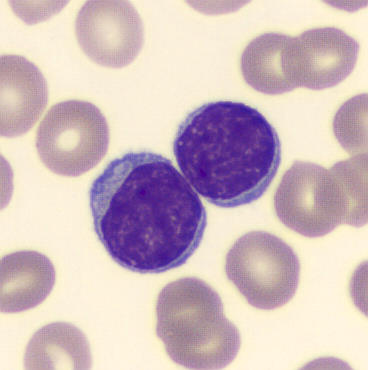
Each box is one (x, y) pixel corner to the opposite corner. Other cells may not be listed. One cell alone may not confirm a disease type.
Blood smear, cell morphology.
Marginal zone lymphoma cell: (88, 146) to (208, 277)
Marginal zone lymphoma cell: (171, 97) to (283, 209)